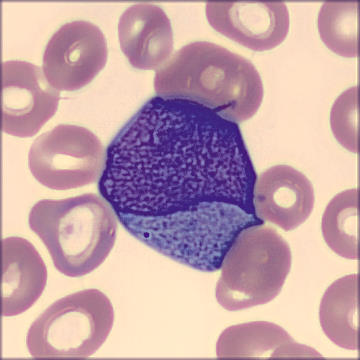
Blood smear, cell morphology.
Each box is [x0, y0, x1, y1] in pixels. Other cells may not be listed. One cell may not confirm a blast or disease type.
[95, 94, 263, 272]: myeloblast